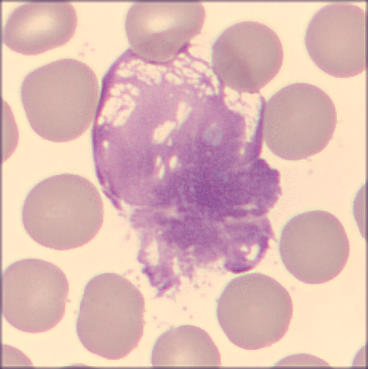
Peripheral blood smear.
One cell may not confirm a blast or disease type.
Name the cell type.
Lysed cell.